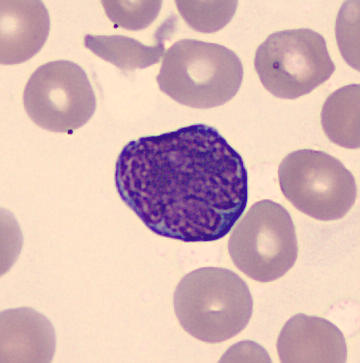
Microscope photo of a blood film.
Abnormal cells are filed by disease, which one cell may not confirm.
Classified as a lymphoblast.